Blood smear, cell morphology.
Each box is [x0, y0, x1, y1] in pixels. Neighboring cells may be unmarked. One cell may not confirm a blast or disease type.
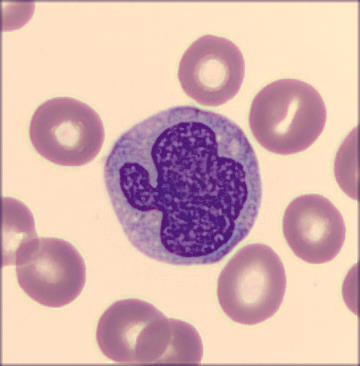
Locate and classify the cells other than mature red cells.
Monocyte: [102, 105, 264, 267]